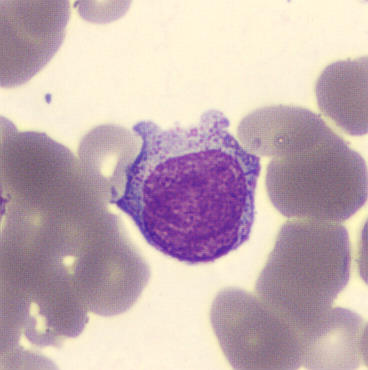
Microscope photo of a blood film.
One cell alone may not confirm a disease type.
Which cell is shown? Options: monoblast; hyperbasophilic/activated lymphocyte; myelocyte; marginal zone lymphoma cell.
Monoblast.